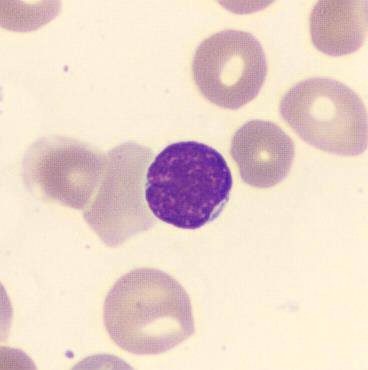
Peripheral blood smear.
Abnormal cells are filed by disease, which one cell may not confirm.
Cell type: follicular lymphoma cell.